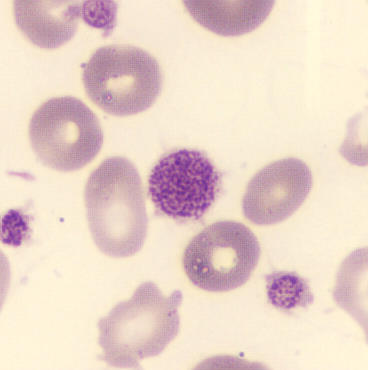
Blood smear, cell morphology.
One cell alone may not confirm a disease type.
Giant platelet.